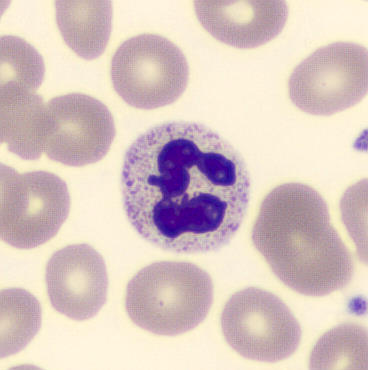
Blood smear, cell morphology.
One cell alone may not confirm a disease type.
Neutrophil.